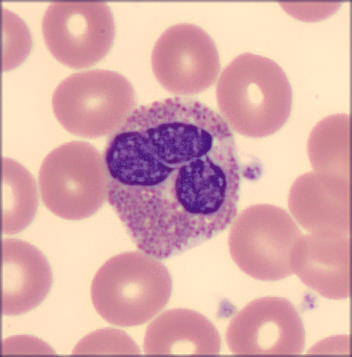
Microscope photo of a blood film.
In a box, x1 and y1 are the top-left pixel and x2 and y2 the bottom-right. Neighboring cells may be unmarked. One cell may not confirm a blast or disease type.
Eosinophil: x1=99 y1=96 x2=243 y2=259